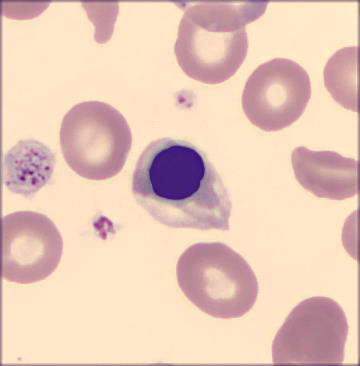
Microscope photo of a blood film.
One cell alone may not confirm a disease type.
This is an erythroblast.